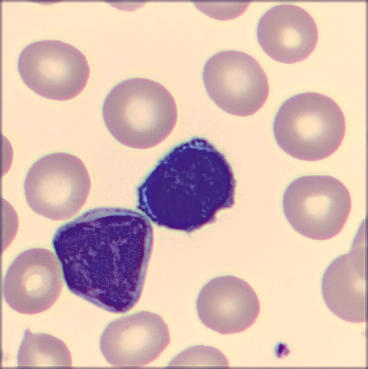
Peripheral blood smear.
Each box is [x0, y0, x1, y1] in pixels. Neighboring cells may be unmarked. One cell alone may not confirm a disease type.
[51, 206, 153, 314]: chronic lymphocytic leukemia cell
[134, 135, 235, 232]: chronic lymphocytic leukemia cell